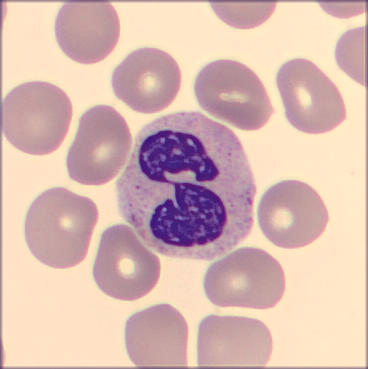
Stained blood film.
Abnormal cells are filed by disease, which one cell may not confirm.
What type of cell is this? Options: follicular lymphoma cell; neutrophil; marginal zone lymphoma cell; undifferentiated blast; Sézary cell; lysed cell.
This is a neutrophil.